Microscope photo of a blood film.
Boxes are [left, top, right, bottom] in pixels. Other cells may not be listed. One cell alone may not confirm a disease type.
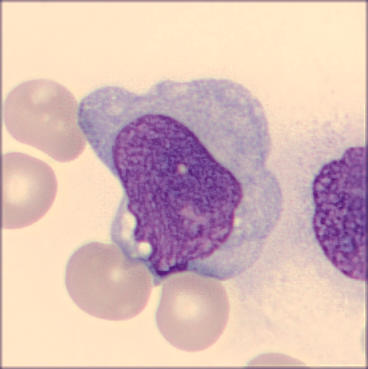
[79, 76, 277, 285]: monoblast